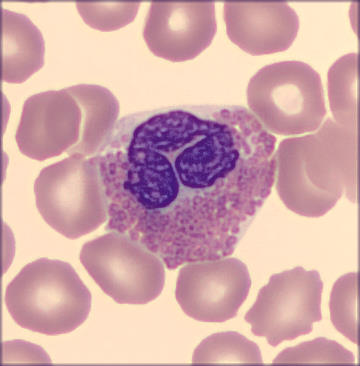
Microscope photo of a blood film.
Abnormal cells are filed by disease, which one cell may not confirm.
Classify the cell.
This is an eosinophil.